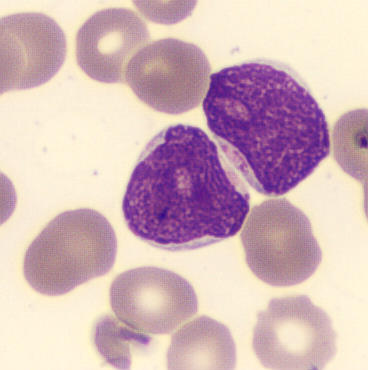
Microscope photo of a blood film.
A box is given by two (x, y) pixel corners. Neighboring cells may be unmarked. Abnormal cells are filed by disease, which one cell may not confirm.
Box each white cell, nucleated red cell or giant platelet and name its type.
Myeloblast: (120, 122)-(251, 254)
Myeloblast: (202, 58)-(332, 196)